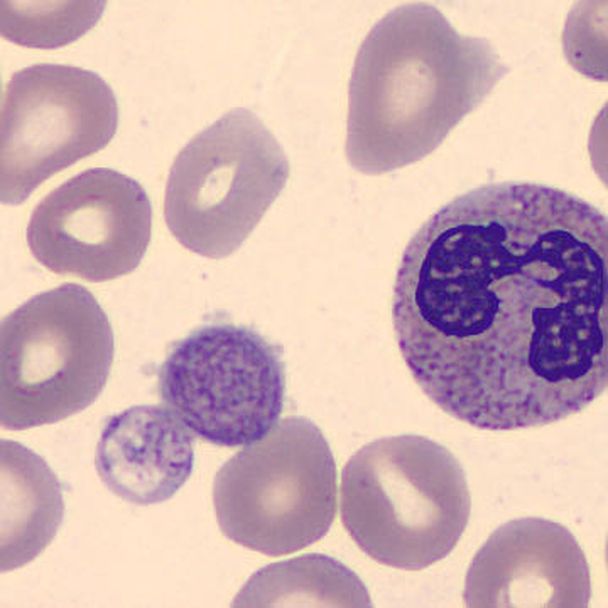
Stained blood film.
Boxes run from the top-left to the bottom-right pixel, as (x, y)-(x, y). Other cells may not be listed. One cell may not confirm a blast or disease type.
Neutrophil: (389, 177)-(608, 434)